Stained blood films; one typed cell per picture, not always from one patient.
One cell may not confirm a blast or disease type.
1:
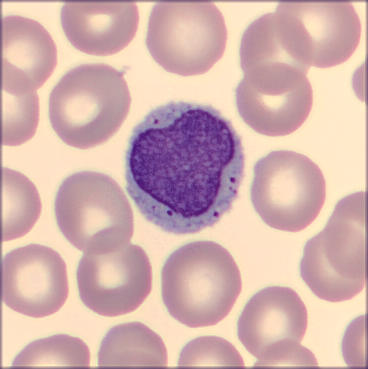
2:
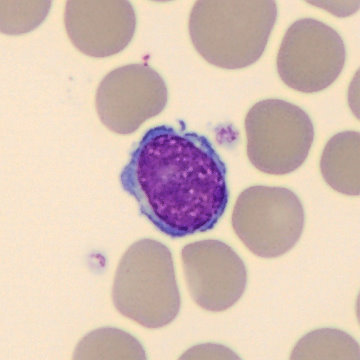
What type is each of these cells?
1: large granular lymphocyte
2: lymphocyte